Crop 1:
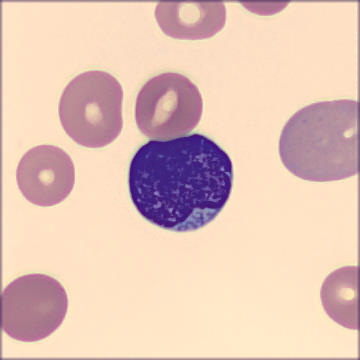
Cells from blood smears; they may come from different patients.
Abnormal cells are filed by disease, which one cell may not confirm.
Lymphoblast.
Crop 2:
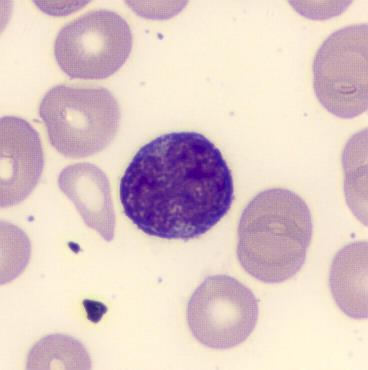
Lymphoblast.
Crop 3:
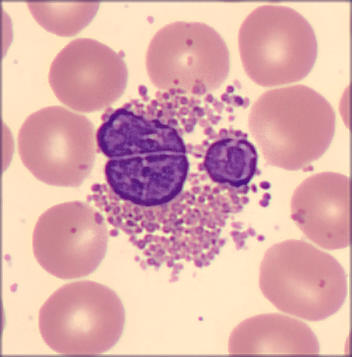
Eosinophil.